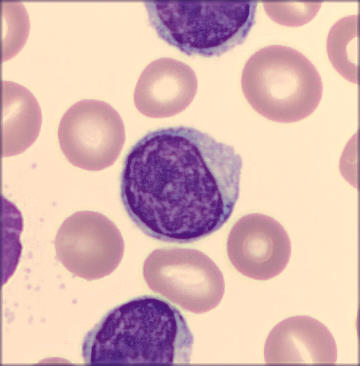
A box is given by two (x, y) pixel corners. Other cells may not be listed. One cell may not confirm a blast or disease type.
Peripheral blood smear.
(79, 295)-(196, 365): chronic lymphocytic leukemia cell
(118, 124)-(242, 244): chronic lymphocytic leukemia cell